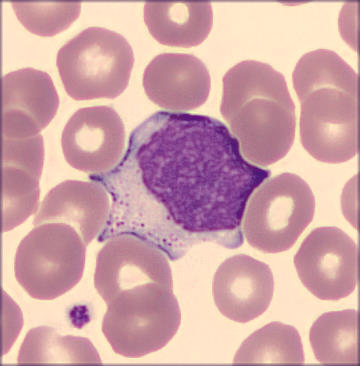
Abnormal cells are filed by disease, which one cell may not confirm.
Peripheral blood smear.
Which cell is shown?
Large granular lymphocyte.